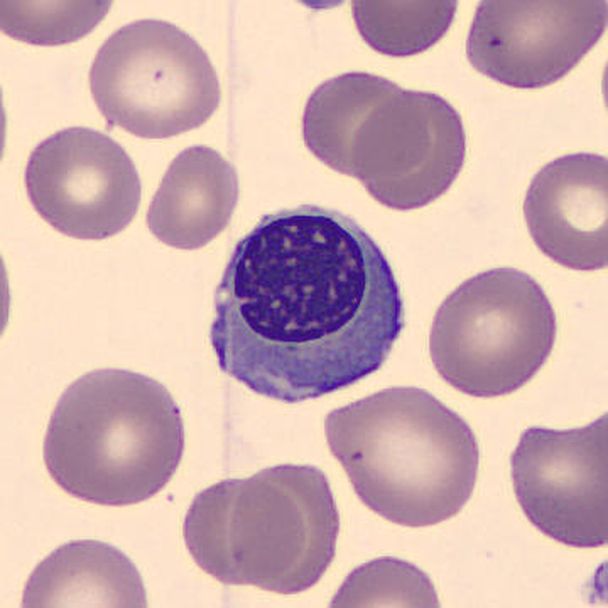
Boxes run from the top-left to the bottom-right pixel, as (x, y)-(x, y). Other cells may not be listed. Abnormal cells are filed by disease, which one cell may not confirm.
Peripheral blood smear.
(214, 202)-(405, 405): erythroblast